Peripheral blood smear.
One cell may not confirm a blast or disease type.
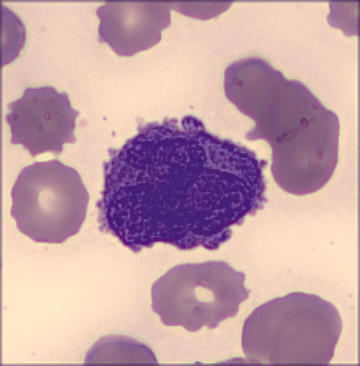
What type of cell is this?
The cell is an acute promyelocytic leukemia (AML-M3) cell.